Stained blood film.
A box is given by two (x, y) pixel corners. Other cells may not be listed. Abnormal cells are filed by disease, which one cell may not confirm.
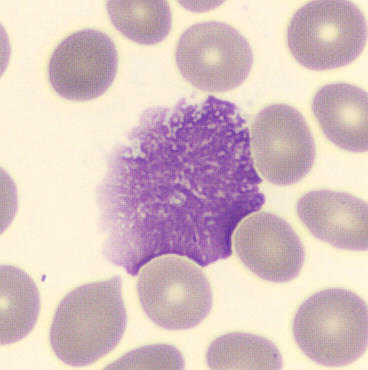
Lysed cell: (96, 91)-(266, 279)